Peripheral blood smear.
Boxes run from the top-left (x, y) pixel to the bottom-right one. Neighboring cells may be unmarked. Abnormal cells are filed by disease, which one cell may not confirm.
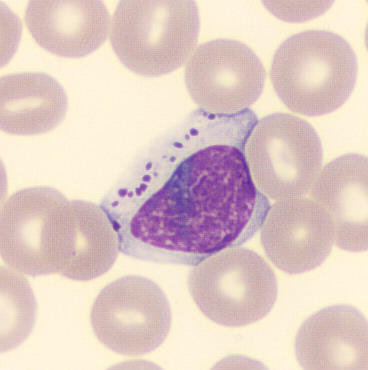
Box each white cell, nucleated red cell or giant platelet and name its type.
Large granular lymphocyte: (101, 106) to (270, 268)